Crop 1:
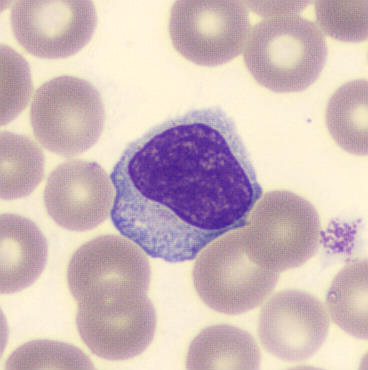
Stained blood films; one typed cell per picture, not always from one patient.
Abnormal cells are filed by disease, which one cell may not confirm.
Hyperbasophilic/activated lymphocyte.
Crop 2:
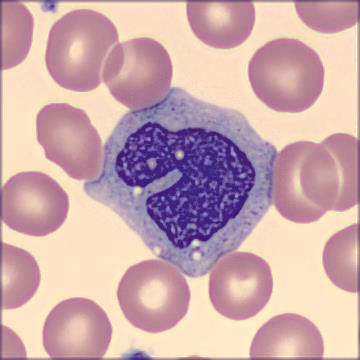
Monocyte.
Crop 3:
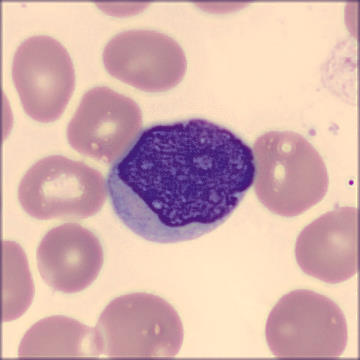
Undifferentiated blast.
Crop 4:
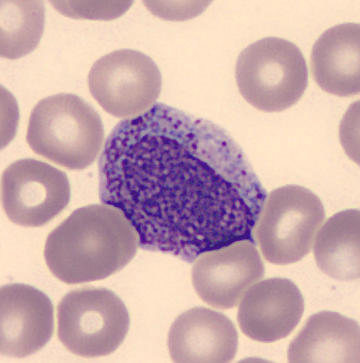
Myelocyte.
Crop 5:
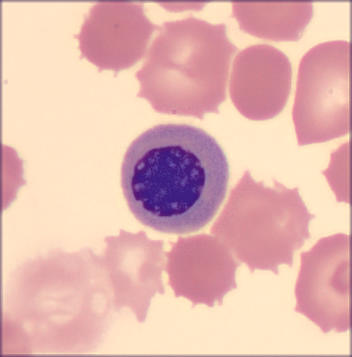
Erythroblast.
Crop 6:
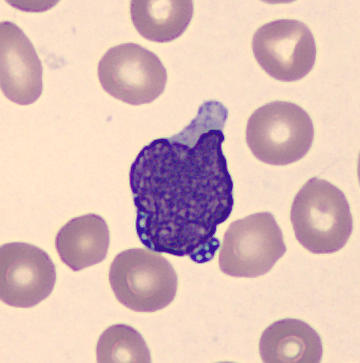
Lymphoblast.